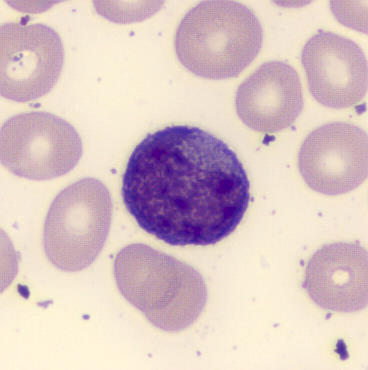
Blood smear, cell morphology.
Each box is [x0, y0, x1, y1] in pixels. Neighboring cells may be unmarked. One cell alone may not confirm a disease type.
Lymphoblast: [121, 121, 253, 250]